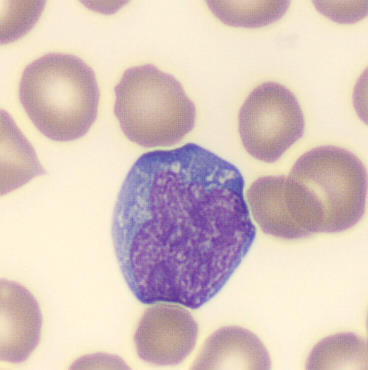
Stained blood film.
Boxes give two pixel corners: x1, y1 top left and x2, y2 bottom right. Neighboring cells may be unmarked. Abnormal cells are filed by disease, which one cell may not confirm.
Hyperbasophilic/activated lymphocyte: x1=107 y1=141 x2=256 y2=310